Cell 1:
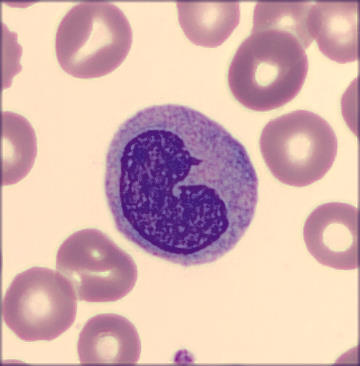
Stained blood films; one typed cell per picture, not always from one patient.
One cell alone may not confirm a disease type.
Monocyte.
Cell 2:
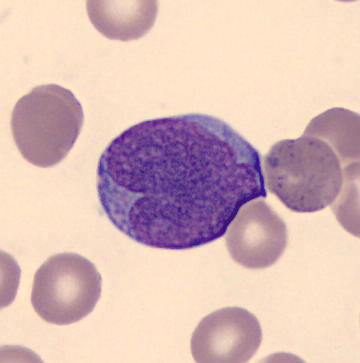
Myeloblast.
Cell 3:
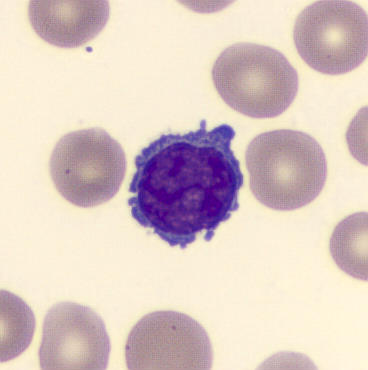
Lymphocyte.
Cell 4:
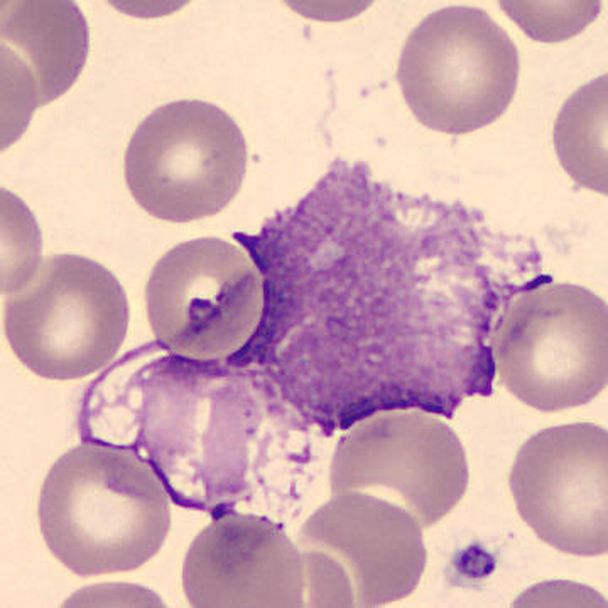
Lysed cell.